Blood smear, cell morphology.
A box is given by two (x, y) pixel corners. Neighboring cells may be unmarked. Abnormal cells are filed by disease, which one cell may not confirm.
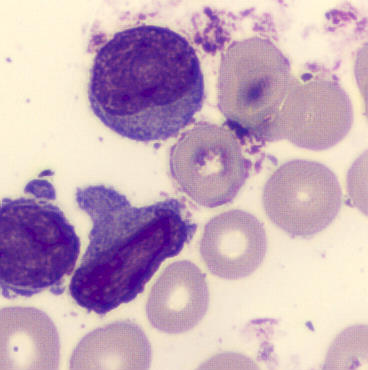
3 cells are marked: lymphoblast (2) and lymphocyte (1).
Lymphoblast: (0, 170)-(80, 300)
Lymphocyte: (79, 184)-(198, 302)
Lymphoblast: (86, 23)-(207, 145)